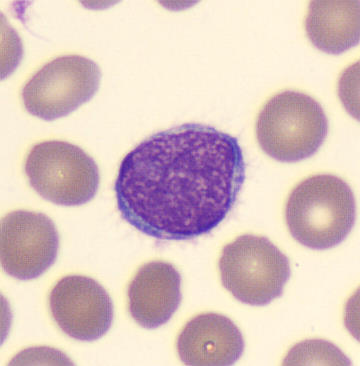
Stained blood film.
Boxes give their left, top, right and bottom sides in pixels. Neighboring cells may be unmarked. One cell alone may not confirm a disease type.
Mantle cell lymphoma cell: left=113, top=118, right=248, bottom=246